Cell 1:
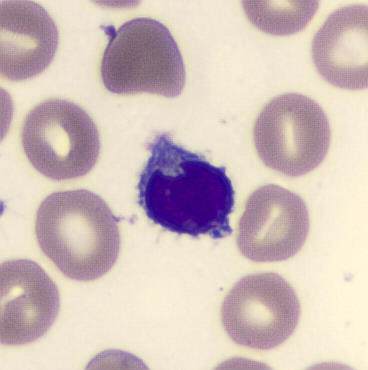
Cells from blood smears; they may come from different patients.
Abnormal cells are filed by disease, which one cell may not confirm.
Lymphocyte.
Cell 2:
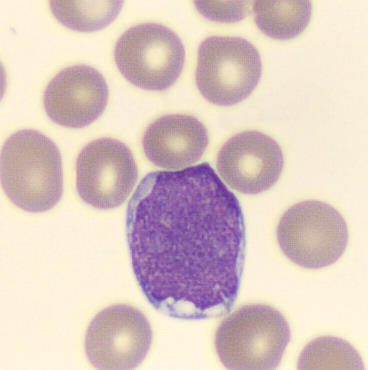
Undifferentiated blast.